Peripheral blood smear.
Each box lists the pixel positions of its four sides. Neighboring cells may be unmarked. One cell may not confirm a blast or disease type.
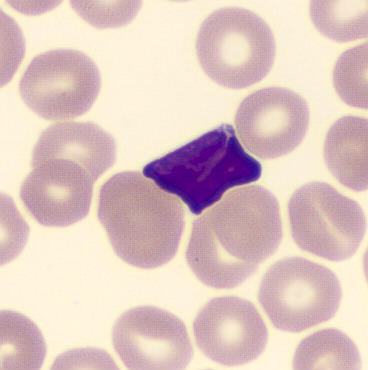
left=143, top=123, right=260, bottom=213: follicular lymphoma cell